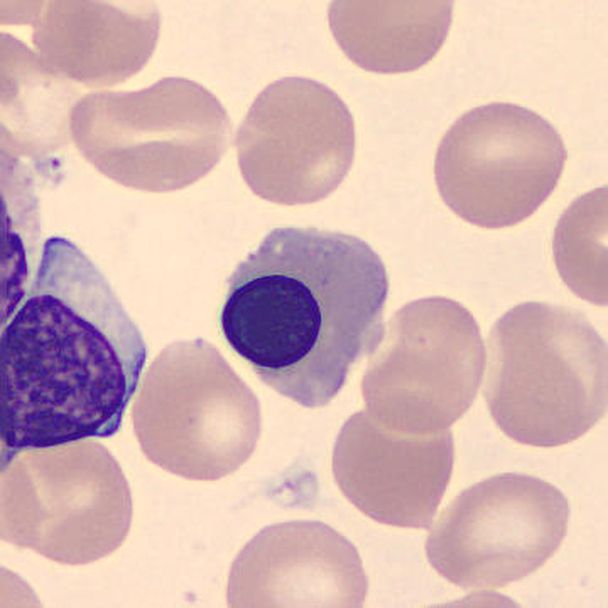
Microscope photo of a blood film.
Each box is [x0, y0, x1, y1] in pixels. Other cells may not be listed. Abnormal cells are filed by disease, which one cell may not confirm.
Erythroblast: [219, 223, 389, 406]